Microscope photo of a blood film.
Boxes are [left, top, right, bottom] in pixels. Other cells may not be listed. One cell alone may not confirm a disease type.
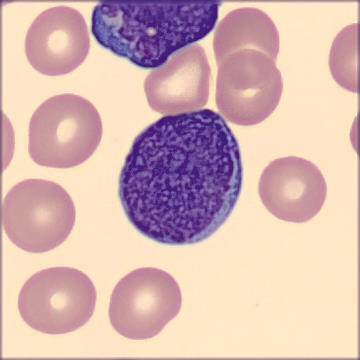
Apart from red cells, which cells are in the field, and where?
Monoblast: [80, 0, 248, 71]
Undifferentiated blast: [117, 108, 246, 245]